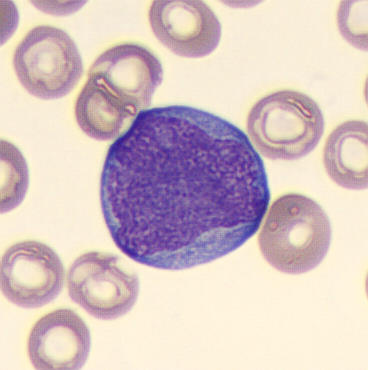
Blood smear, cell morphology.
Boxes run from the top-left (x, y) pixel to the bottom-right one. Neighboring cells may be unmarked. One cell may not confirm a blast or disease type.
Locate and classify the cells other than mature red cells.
Acute promyelocytic leukemia (AML-M3) cell: (94, 101) to (273, 273)